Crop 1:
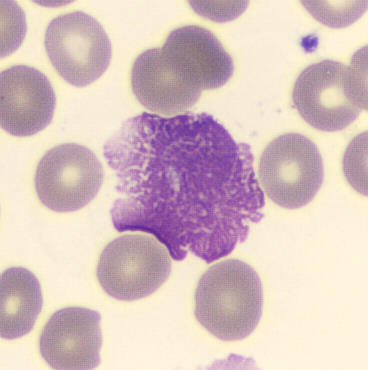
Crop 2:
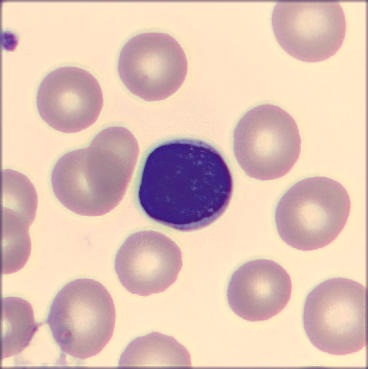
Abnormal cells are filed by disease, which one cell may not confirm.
Separate pictures from peripheral blood smears.
Crop 1: lysed cell
Crop 2: chronic lymphocytic leukemia cell